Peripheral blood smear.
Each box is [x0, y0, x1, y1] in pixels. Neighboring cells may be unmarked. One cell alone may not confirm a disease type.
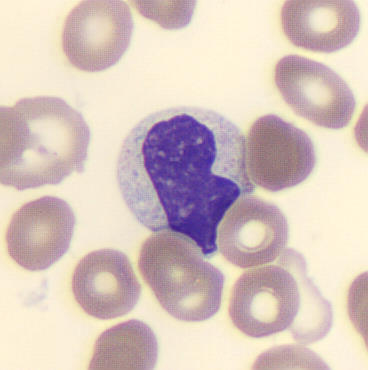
Metamyelocyte: [112, 101, 252, 257]